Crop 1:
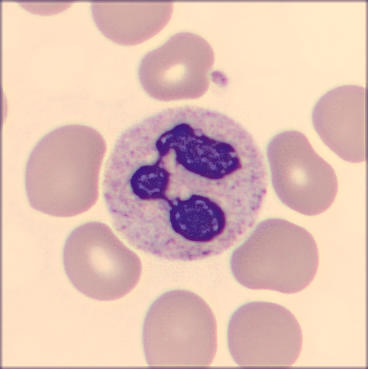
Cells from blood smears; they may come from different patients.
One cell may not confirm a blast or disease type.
Neutrophil.
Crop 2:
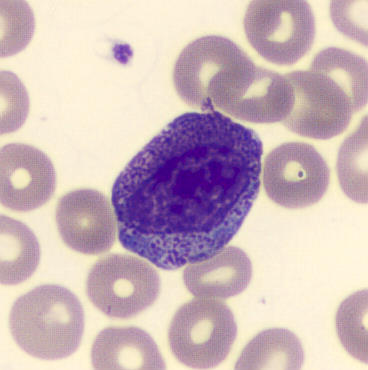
Promyelocyte.